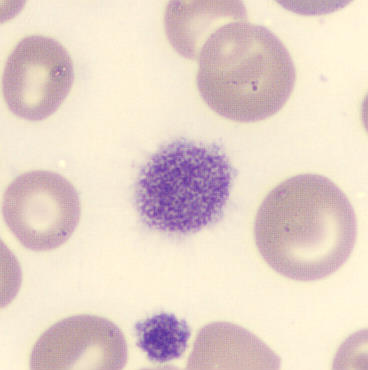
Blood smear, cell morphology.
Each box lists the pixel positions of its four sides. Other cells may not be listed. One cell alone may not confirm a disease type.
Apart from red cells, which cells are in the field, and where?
Giant platelet: left=131, top=136, right=238, bottom=242